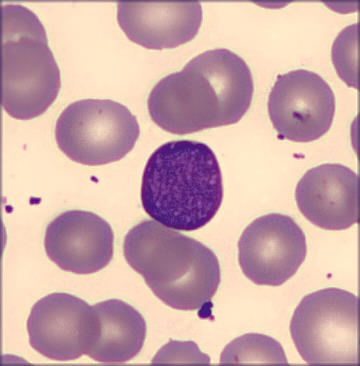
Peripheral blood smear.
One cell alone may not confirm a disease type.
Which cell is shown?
This is a follicular lymphoma cell.